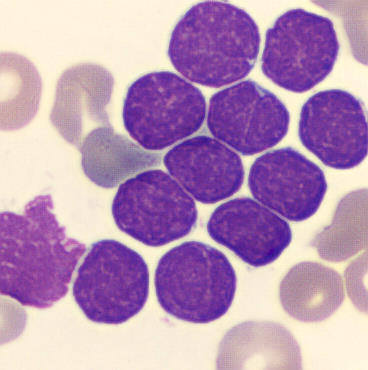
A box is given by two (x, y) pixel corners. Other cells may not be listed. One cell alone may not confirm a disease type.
Peripheral blood smear.
10 cells are marked: follicular lymphoma cell (9) and lysed cell (1).
Lysed cell: (0, 188)-(55, 299)
Follicular lymphoma cell: (66, 228)-(141, 325)
Follicular lymphoma cell: (110, 170)-(196, 246)
Follicular lymphoma cell: (121, 68)-(205, 148)
Follicular lymphoma cell: (148, 233)-(238, 315)
Follicular lymphoma cell: (166, 0)-(261, 89)
Follicular lymphoma cell: (209, 187)-(289, 255)
Follicular lymphoma cell: (243, 124)-(323, 211)
Follicular lymphoma cell: (262, 5)-(337, 91)
Follicular lymphoma cell: (299, 84)-(364, 166)